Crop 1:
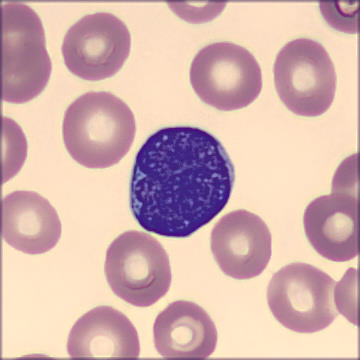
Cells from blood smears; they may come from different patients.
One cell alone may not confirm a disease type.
Undifferentiated blast.
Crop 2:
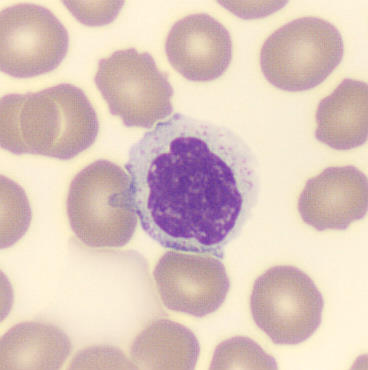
Large granular lymphocyte.
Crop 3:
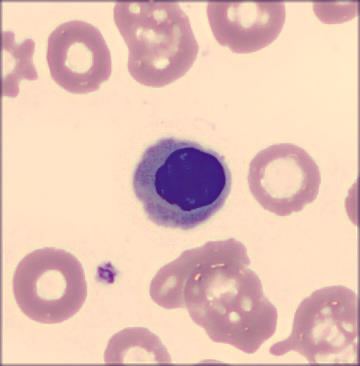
Erythroblast.